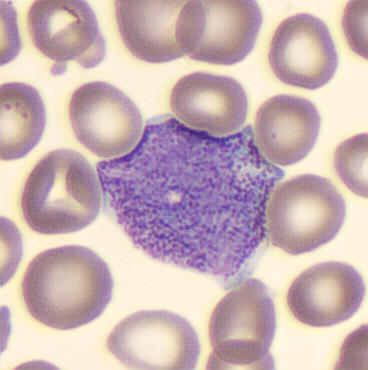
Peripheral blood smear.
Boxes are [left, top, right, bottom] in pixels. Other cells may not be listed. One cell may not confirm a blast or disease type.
Promyelocyte: [93, 109, 283, 282]